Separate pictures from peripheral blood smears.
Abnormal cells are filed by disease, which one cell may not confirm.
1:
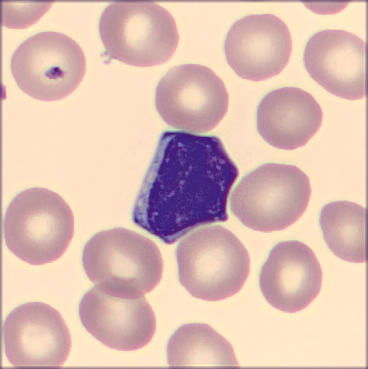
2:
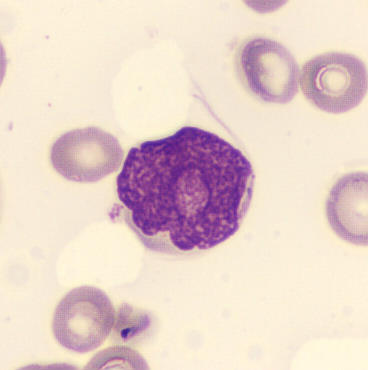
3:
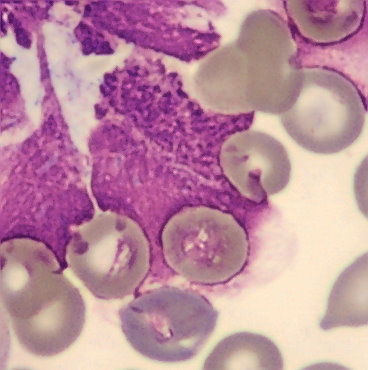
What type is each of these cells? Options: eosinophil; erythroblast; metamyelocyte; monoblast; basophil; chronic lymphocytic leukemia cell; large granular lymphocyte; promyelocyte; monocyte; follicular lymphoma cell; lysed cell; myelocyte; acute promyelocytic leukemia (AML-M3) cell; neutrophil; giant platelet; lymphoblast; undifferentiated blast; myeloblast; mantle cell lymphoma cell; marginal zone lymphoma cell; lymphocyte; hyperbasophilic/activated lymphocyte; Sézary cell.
1: chronic lymphocytic leukemia cell
2: lymphoblast
3: lysed cell